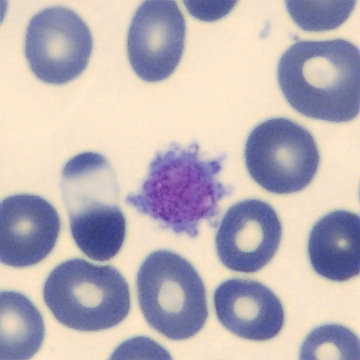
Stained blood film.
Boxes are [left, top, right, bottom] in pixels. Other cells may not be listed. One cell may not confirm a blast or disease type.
[127, 138, 227, 237]: giant platelet